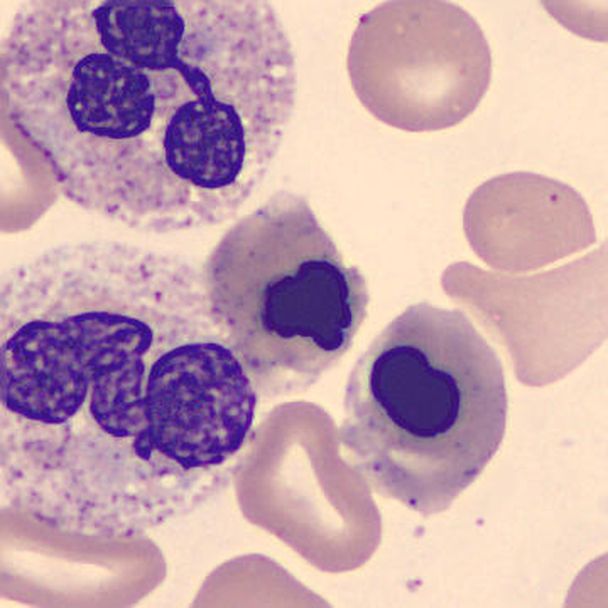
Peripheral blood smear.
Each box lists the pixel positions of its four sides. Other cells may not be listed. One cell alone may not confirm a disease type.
left=4, top=0, right=297, bottom=236: neutrophil
left=205, top=192, right=368, bottom=395: erythroblast
left=352, top=291, right=521, bottom=501: erythroblast
3 cells are marked: erythroblast (2) and neutrophil (1).